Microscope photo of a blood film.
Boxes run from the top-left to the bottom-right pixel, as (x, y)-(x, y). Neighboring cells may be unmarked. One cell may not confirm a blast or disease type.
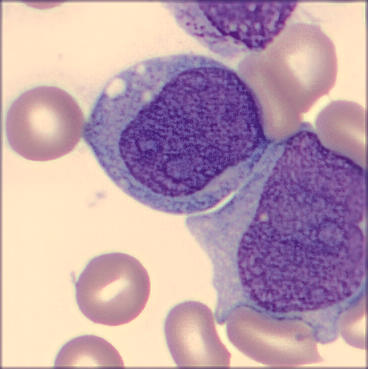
Monoblast: (82, 51)-(270, 217)
Monoblast: (190, 124)-(365, 343)